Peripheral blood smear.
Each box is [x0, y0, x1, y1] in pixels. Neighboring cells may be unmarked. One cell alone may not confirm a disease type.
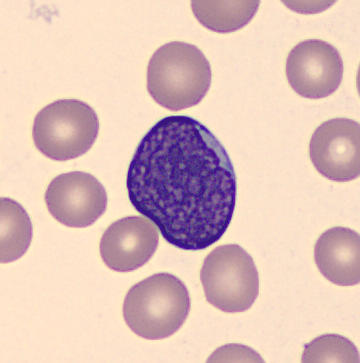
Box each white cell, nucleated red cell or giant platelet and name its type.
Lymphoblast: [124, 113, 239, 252]